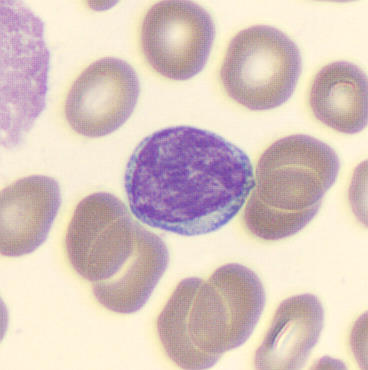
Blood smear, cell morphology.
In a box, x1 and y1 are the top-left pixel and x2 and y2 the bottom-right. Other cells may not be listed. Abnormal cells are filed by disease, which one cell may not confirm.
Chronic lymphocytic leukemia cell: x1=0 y1=0 x2=54 y2=155
Chronic lymphocytic leukemia cell: x1=119 y1=119 x2=259 y2=239